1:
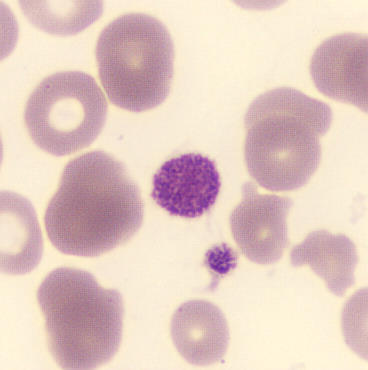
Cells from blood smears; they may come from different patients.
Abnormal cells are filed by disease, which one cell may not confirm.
Giant platelet.
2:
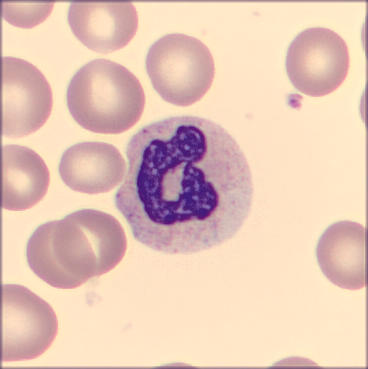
Neutrophil.
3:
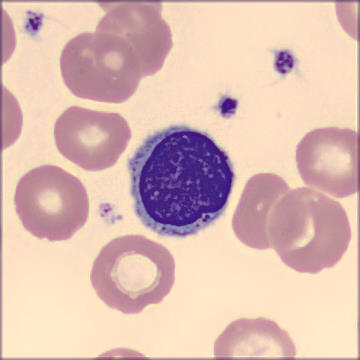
Large granular lymphocyte.
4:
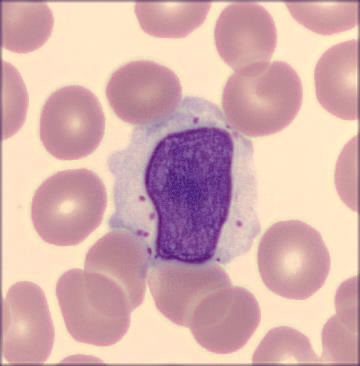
Large granular lymphocyte.
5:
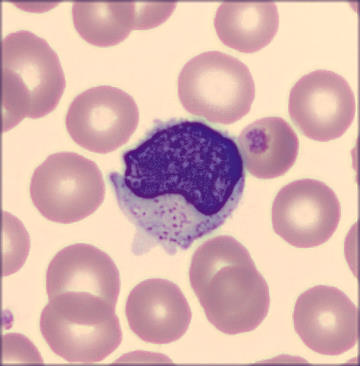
Large granular lymphocyte.
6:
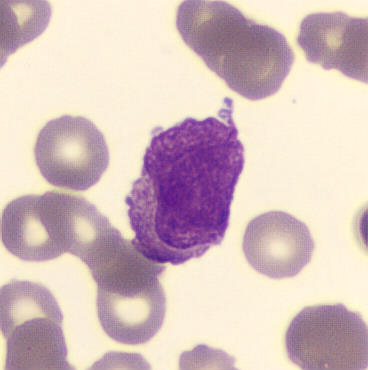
Acute promyelocytic leukemia (AML-M3) cell.